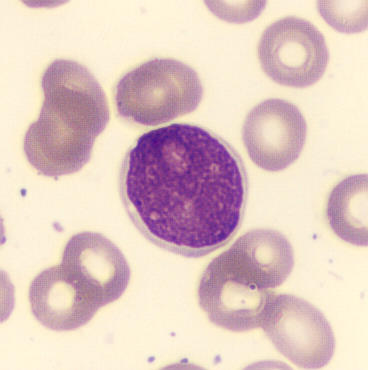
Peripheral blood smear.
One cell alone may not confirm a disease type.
Lymphoblast.